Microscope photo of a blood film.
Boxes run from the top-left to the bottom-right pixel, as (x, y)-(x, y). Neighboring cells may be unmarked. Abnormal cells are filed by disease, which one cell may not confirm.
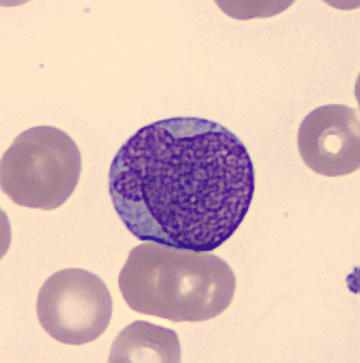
Myeloblast: (105, 114)-(257, 255)